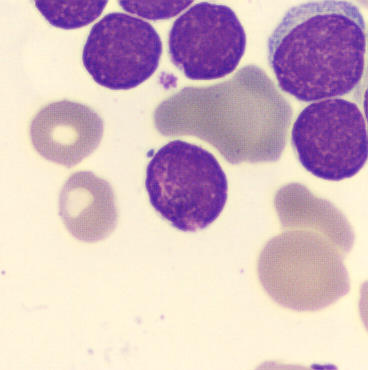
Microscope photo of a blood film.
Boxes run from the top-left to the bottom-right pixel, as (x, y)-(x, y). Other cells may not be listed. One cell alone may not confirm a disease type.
4 cells are marked: follicular lymphoma cell (4).
(74, 10)-(161, 85): follicular lymphoma cell
(144, 138)-(229, 235): follicular lymphoma cell
(166, 2)-(249, 82): follicular lymphoma cell
(277, 96)-(368, 185): follicular lymphoma cell